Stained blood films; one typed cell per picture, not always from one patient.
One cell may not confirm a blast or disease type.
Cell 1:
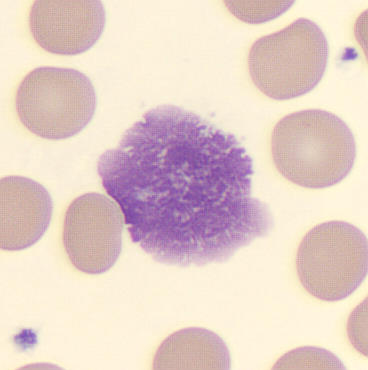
Lysed cell.
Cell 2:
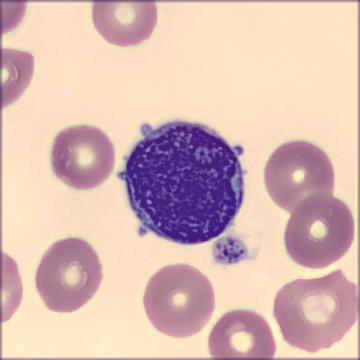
Undifferentiated blast.
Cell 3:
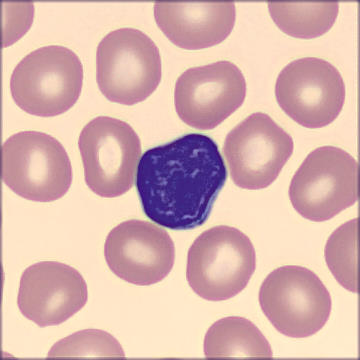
Chronic lymphocytic leukemia cell.
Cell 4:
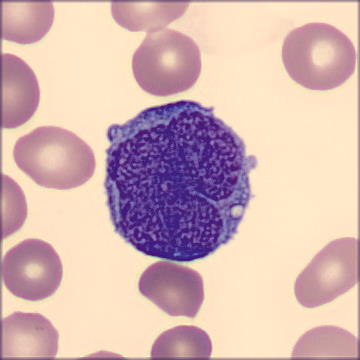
Acute promyelocytic leukemia (AML-M3) cell.
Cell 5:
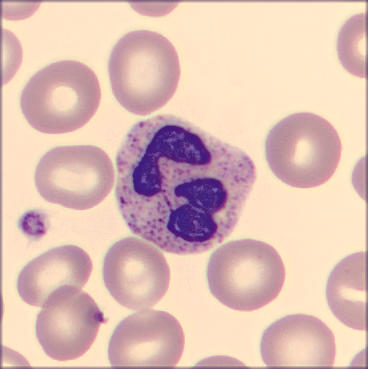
Neutrophil.
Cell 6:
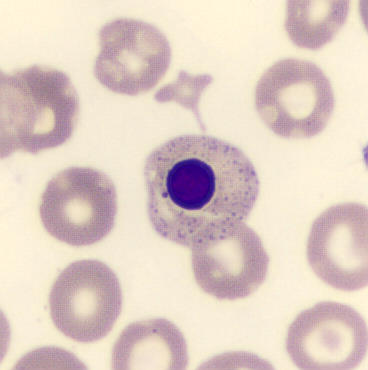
Erythroblast.
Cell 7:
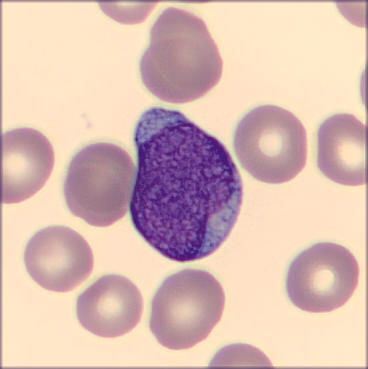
Undifferentiated blast.
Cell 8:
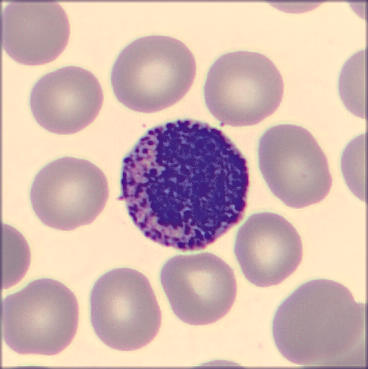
Basophil.